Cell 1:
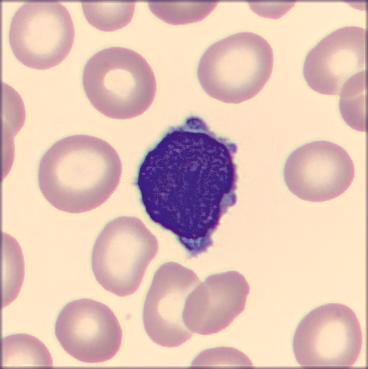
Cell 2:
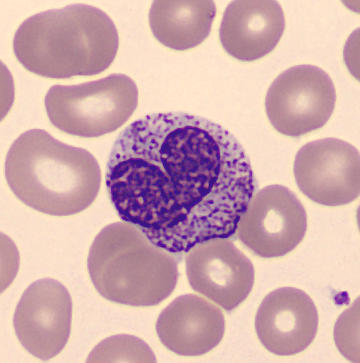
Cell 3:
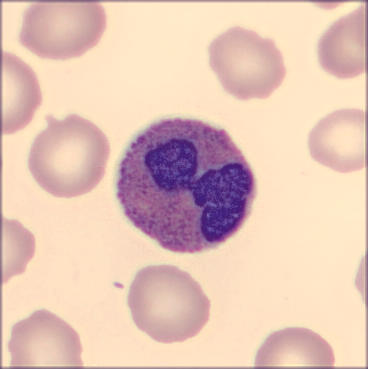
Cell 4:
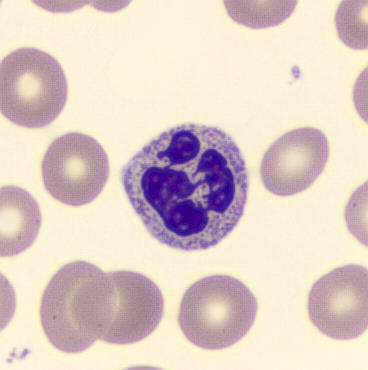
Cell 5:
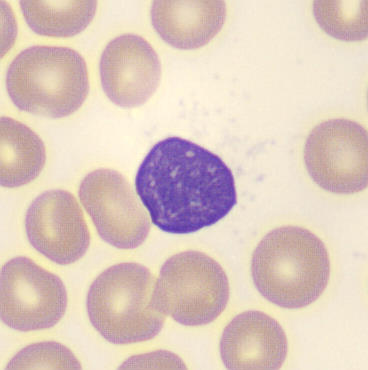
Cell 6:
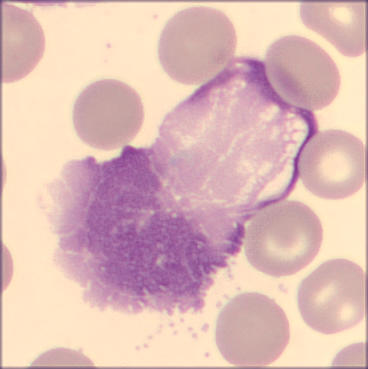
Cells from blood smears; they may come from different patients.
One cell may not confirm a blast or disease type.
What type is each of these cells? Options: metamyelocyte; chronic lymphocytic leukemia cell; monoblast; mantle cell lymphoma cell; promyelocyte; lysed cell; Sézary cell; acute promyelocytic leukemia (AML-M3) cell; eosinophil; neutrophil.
Cell 1: Sézary cell
Cell 2: metamyelocyte
Cell 3: eosinophil
Cell 4: neutrophil
Cell 5: lysed cell
Cell 6: lysed cell